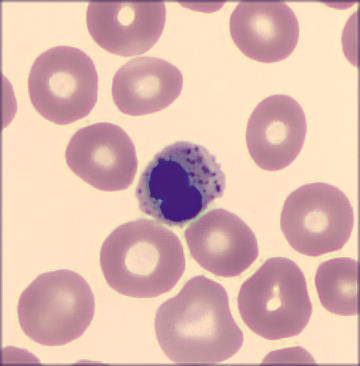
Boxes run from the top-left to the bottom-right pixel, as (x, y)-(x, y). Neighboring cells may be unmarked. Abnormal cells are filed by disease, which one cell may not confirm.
Blood smear, cell morphology.
Erythroblast: (133, 141)-(227, 224)